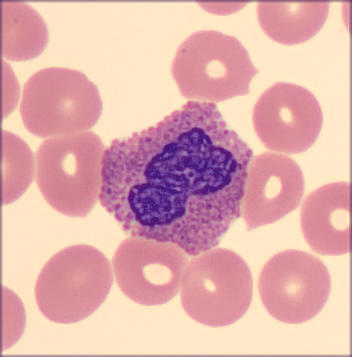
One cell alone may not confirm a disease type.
Stained blood film.
Eosinophil.